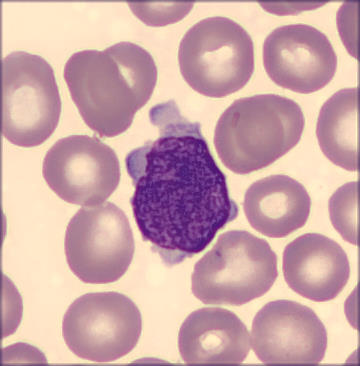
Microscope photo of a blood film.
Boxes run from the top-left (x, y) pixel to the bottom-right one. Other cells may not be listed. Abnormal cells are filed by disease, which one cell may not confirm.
(124, 108) to (235, 267): Sézary cell